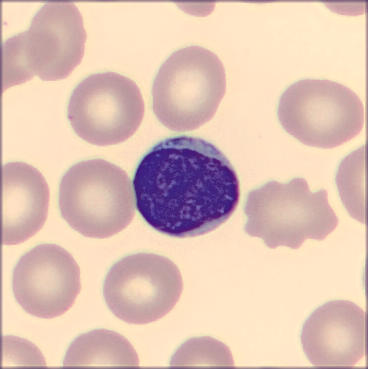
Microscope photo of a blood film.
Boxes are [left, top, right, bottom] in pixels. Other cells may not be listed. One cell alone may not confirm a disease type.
[130, 133, 240, 239]: chronic lymphocytic leukemia cell